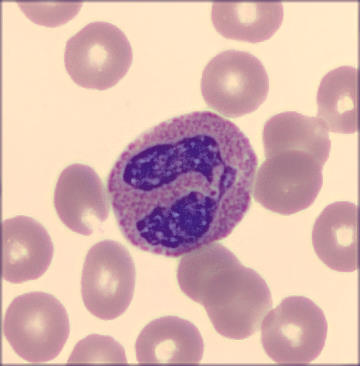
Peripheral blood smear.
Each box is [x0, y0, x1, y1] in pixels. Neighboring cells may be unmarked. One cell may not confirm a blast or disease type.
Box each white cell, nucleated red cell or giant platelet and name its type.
Eosinophil: [106, 110, 258, 259]